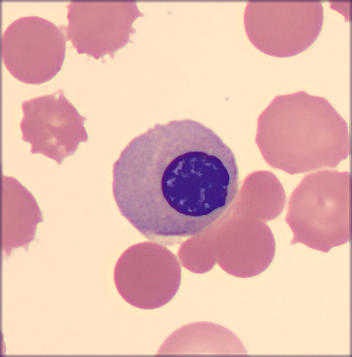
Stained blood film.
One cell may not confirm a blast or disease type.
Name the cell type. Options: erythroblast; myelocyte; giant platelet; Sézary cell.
Erythroblast.